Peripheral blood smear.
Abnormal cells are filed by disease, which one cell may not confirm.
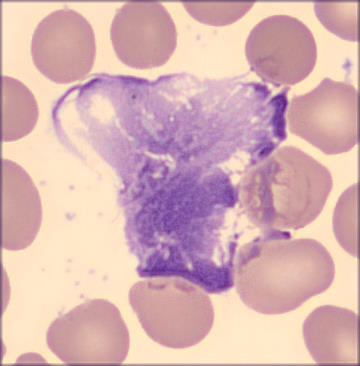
Classified as a lysed cell.